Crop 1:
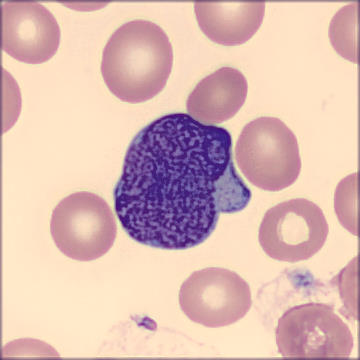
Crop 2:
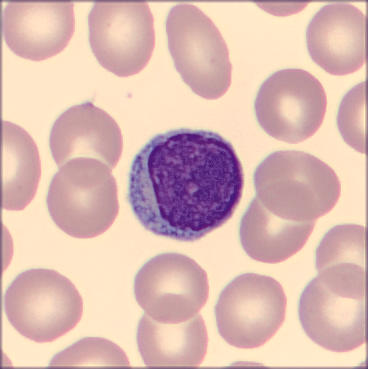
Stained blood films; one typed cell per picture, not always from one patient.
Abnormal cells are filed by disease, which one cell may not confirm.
Crop 1: undifferentiated blast
Crop 2: lymphocyte